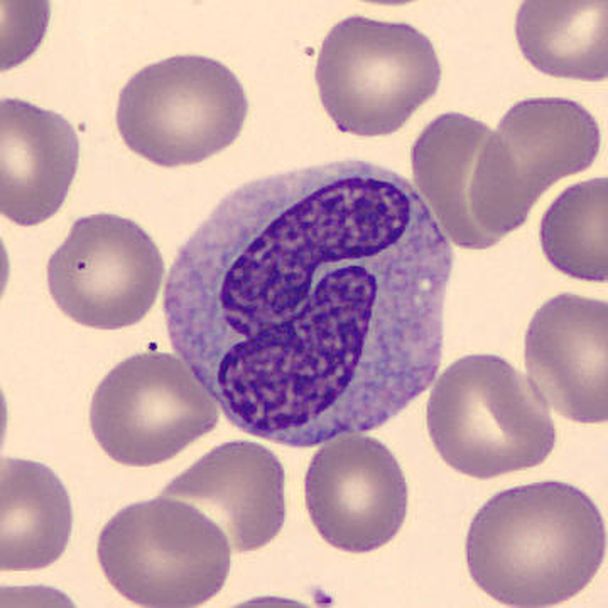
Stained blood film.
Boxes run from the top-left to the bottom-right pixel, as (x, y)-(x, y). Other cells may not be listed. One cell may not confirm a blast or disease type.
Monocyte: (161, 157)-(457, 450)